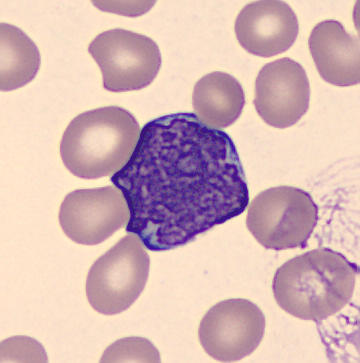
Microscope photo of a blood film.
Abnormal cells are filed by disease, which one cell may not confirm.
Lymphoblast.